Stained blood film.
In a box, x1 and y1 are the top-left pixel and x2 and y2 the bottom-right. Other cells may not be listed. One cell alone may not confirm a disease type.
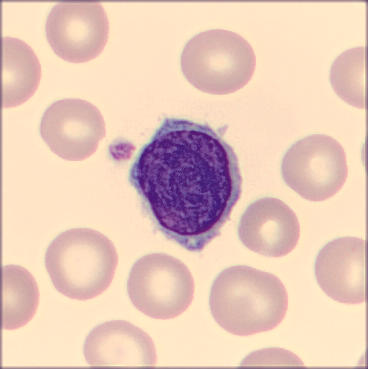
x1=128 y1=115 x2=242 y2=251: Sézary cell